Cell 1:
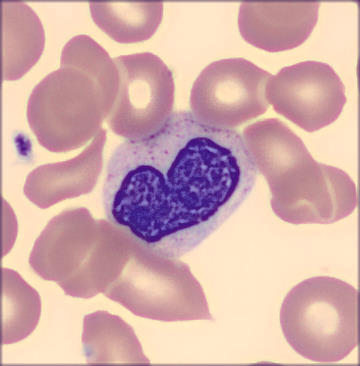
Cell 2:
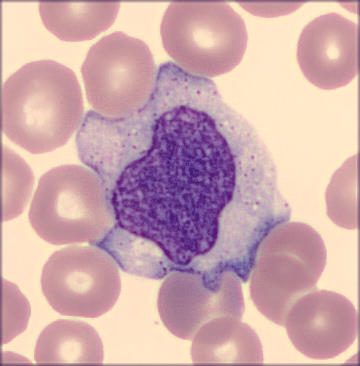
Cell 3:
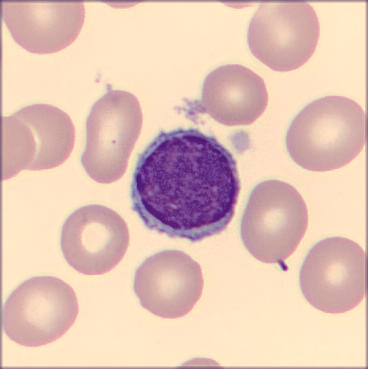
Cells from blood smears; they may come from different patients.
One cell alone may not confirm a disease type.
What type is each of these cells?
Cell 1: metamyelocyte
Cell 2: monocyte
Cell 3: lymphocyte